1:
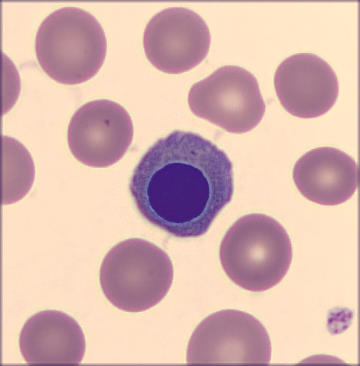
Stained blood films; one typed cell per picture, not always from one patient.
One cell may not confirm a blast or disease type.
Erythroblast.
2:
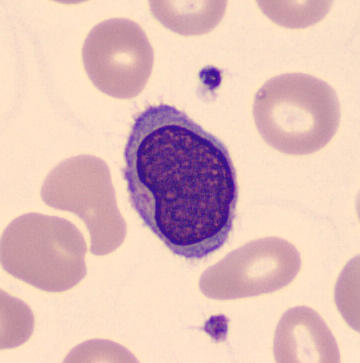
Marginal zone lymphoma cell.
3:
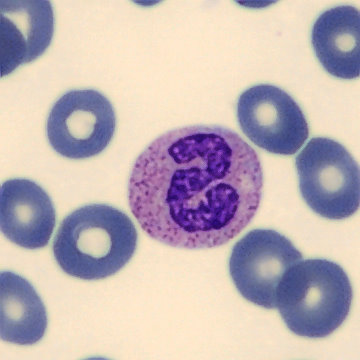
Neutrophil.
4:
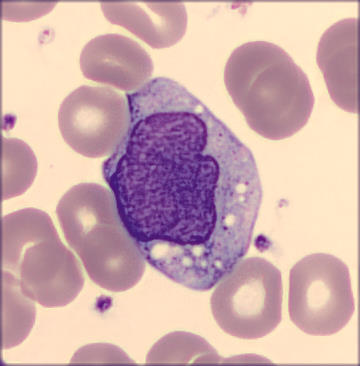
Monocyte.
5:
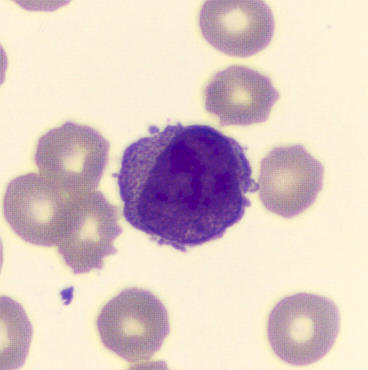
Acute promyelocytic leukemia (AML-M3) cell.
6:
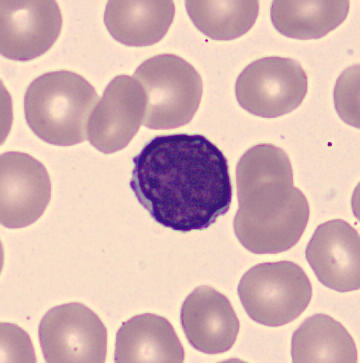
Sézary cell.
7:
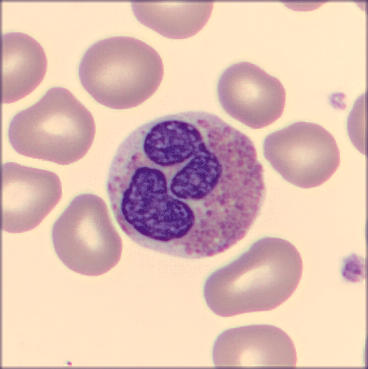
Eosinophil.
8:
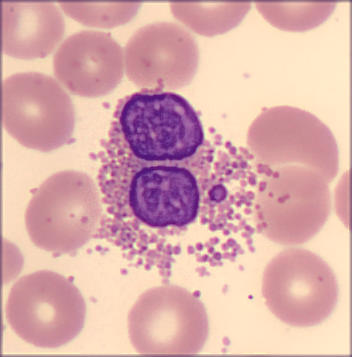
Eosinophil.